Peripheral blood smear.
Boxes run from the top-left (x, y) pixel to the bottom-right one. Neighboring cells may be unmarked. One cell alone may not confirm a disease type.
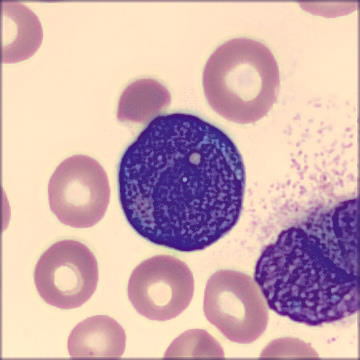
Acute promyelocytic leukemia (AML-M3) cell: (114, 111) to (250, 255)
Lysed cell: (261, 169) to (360, 323)